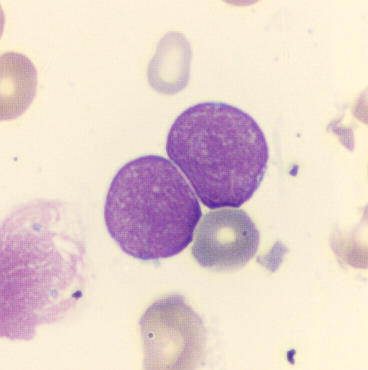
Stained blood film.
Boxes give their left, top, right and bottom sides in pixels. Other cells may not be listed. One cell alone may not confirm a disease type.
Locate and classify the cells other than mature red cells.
Lymphoblast: left=102, top=154, right=201, bottom=261
Lymphoblast: left=164, top=98, right=270, bottom=209